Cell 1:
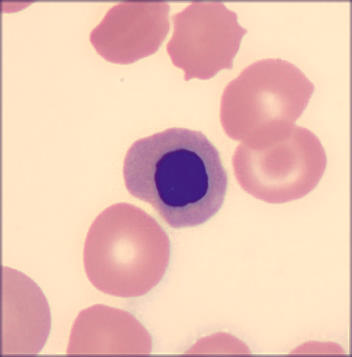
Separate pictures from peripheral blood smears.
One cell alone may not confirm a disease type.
Erythroblast.
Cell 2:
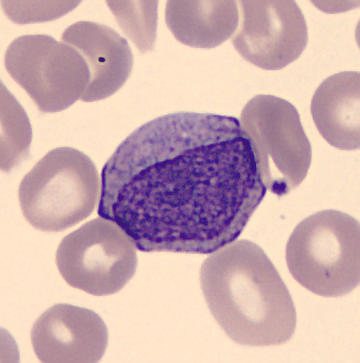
Myelocyte.
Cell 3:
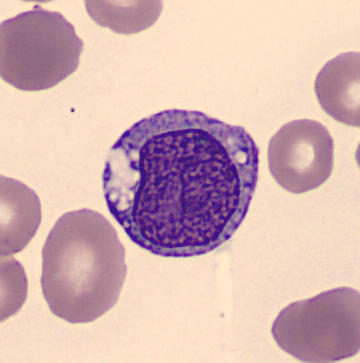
Monoblast.